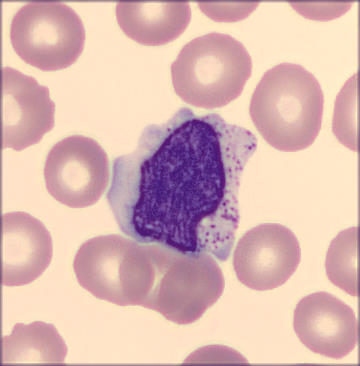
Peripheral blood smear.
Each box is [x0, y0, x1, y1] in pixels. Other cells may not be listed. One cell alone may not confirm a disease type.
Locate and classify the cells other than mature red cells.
Large granular lymphocyte: [107, 107, 255, 262]